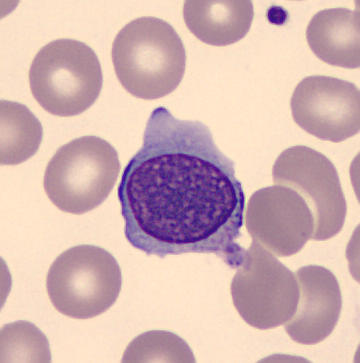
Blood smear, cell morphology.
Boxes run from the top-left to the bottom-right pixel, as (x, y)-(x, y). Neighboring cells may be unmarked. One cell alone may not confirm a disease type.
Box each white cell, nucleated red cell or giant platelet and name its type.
Hyperbasophilic/activated lymphocyte: (118, 111)-(245, 260)